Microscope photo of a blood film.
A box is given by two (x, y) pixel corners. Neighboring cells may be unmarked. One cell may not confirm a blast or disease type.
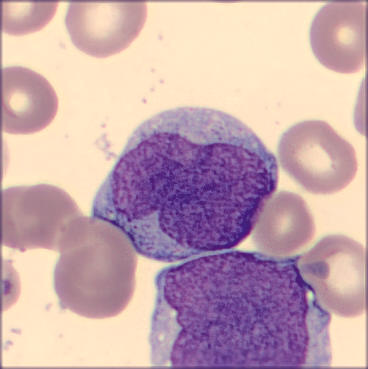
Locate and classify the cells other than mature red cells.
Monoblast: (90, 106)-(273, 265)
Monoblast: (146, 247)-(332, 369)